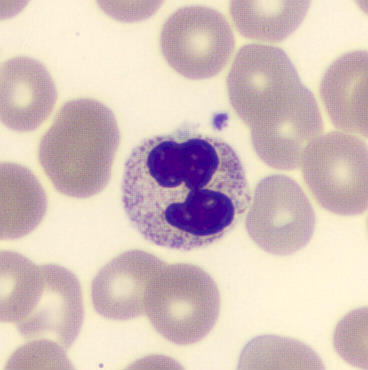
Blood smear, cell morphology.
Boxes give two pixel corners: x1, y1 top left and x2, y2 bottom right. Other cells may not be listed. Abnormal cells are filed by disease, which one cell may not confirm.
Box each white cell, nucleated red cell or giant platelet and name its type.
Neutrophil: x1=118 y1=126 x2=247 y2=252